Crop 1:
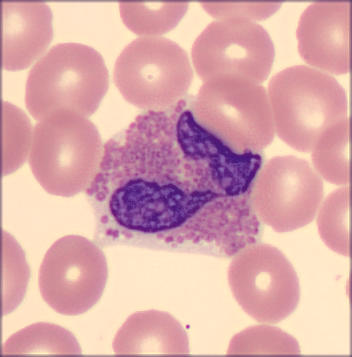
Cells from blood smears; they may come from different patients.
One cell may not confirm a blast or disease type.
Eosinophil.
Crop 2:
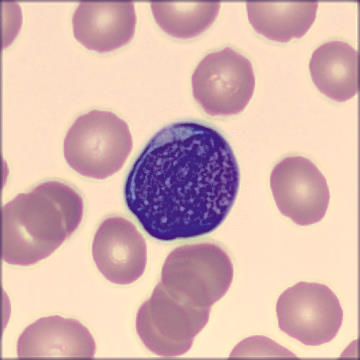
Lymphoblast.